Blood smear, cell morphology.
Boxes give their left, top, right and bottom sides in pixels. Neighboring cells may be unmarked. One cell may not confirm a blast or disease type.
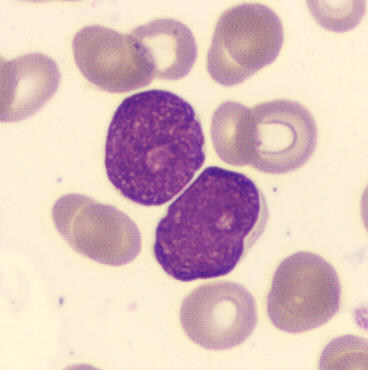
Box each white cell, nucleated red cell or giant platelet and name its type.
Lymphoblast: left=102, top=88, right=205, bottom=208
Lymphoblast: left=152, top=163, right=269, bottom=285